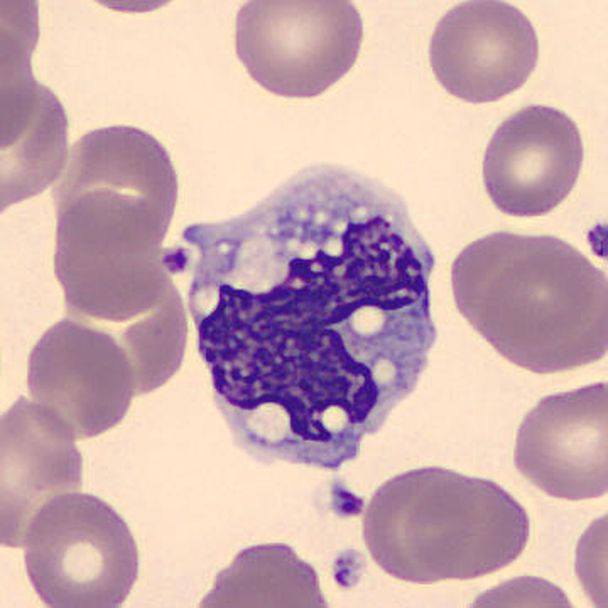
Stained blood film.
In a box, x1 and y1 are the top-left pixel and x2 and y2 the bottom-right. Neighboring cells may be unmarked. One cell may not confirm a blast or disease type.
x1=187 y1=165 x2=440 y2=473: monocyte